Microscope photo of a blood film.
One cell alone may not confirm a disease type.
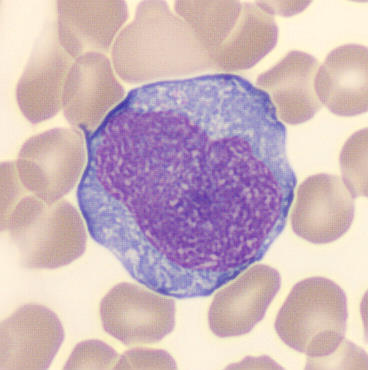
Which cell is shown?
Hyperbasophilic/activated lymphocyte.